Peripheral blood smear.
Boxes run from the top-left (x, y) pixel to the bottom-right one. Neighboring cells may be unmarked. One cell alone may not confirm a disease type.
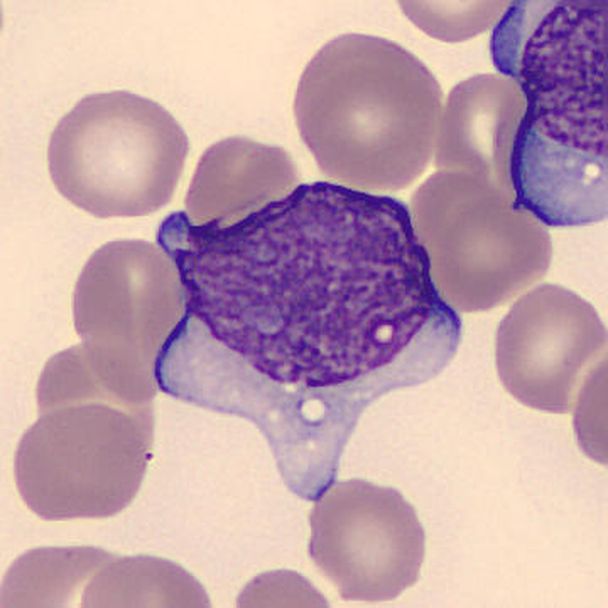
Myeloblast: (156, 161) to (455, 497)